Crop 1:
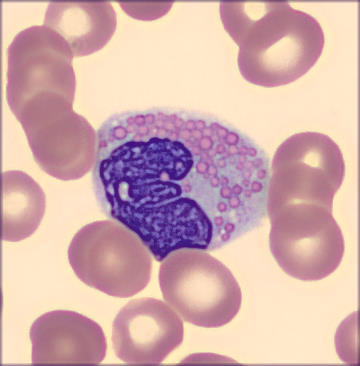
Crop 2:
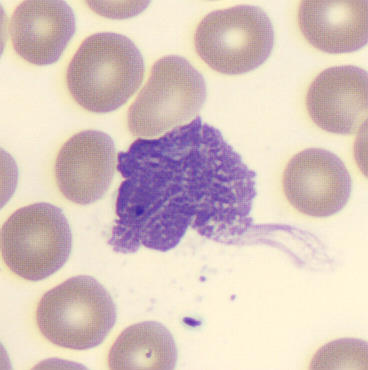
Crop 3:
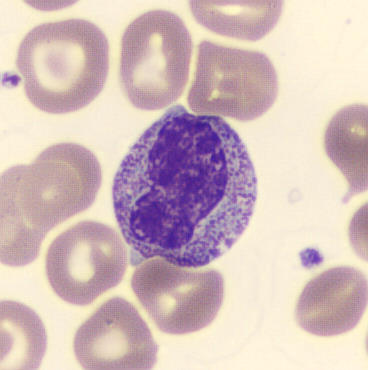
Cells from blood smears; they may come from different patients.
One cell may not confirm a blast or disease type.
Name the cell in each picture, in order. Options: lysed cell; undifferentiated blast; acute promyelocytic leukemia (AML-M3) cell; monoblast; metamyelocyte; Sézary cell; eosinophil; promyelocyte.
Crop 1: eosinophil
Crop 2: lysed cell
Crop 3: metamyelocyte